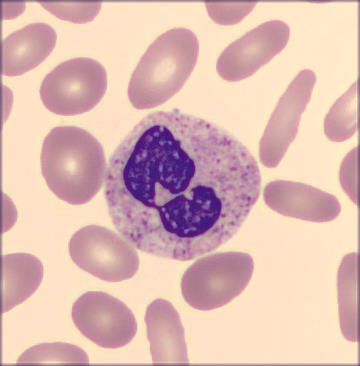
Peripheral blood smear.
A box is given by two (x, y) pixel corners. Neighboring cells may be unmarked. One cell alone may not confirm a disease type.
(102, 108)-(259, 262): neutrophil